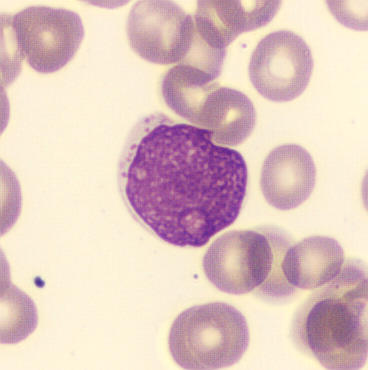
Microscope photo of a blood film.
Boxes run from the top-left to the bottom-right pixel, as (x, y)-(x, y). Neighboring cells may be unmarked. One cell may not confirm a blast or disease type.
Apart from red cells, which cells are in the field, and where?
Lymphoblast: (115, 111)-(249, 249)